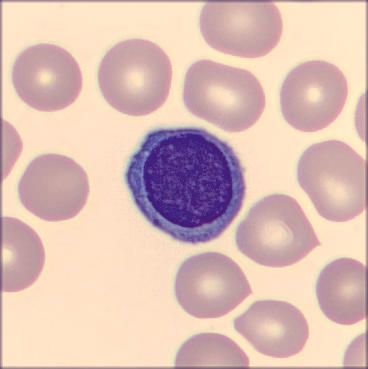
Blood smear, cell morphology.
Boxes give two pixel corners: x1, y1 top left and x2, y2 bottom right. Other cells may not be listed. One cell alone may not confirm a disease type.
x1=123 y1=124 x2=247 y2=245: lymphocyte